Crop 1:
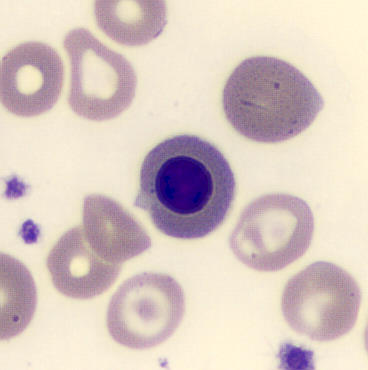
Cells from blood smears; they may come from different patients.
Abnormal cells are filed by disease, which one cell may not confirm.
Erythroblast.
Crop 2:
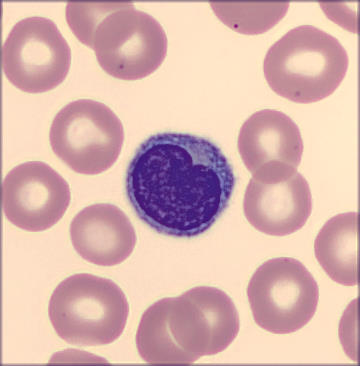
Lymphocyte.
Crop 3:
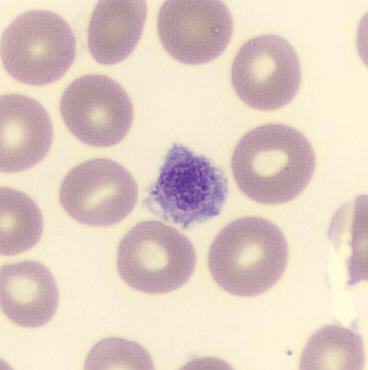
Giant platelet.
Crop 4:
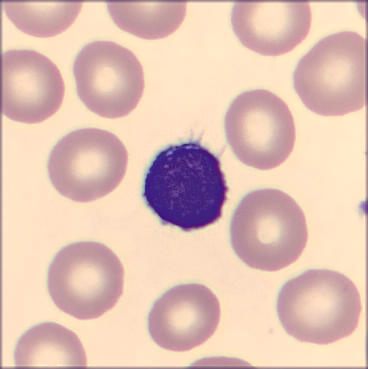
Chronic lymphocytic leukemia cell.
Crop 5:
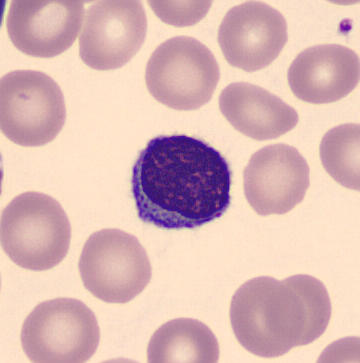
Chronic lymphocytic leukemia cell.
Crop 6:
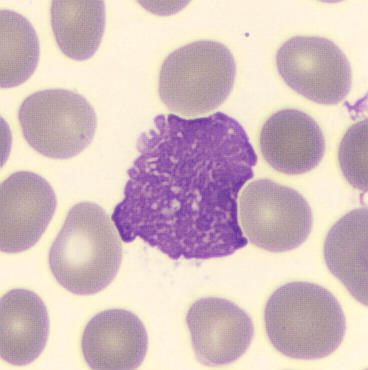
Lysed cell.